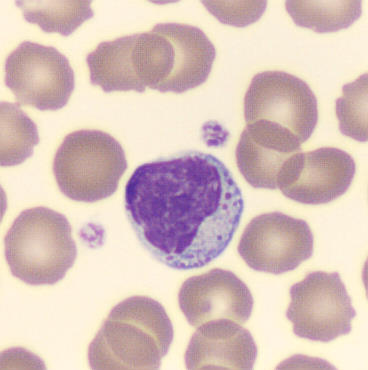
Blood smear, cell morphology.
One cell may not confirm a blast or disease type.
Large granular lymphocyte.